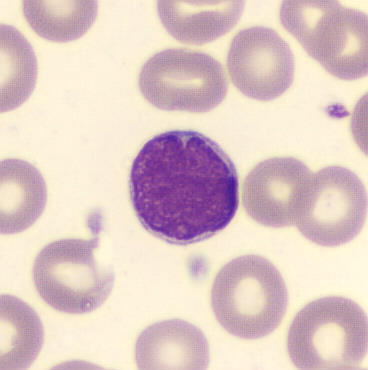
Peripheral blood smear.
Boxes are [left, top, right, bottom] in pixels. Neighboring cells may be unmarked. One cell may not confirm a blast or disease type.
[127, 126, 241, 247]: mantle cell lymphoma cell